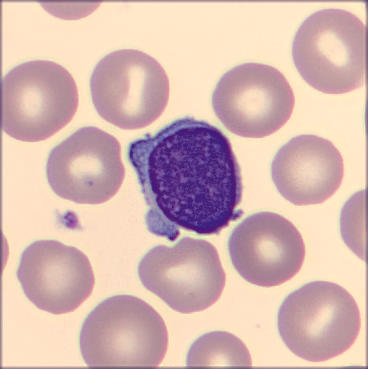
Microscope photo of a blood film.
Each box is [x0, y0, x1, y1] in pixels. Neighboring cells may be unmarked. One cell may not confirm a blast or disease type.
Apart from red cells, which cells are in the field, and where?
Lymphocyte: [127, 115, 244, 240]